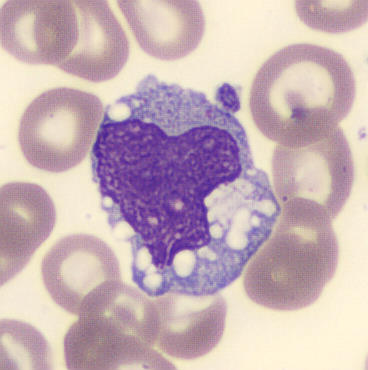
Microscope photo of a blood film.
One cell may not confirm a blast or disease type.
Monocyte.